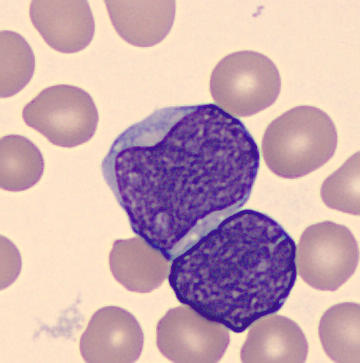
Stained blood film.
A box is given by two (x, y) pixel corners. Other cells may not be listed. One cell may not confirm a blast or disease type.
Lymphoblast: (103, 101)-(261, 258)
Lymphoblast: (169, 207)-(297, 331)